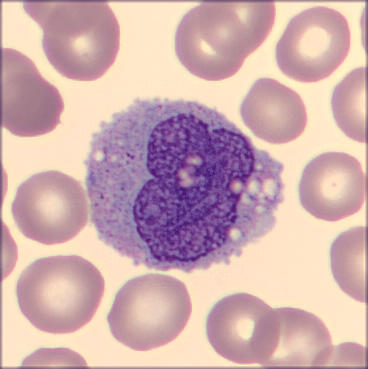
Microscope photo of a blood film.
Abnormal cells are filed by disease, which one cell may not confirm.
Classified as a monocyte.